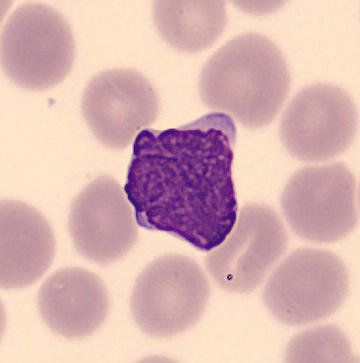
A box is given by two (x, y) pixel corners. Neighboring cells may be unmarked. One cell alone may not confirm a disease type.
Blood smear, cell morphology.
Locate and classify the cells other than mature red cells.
Sézary cell: (124, 113)-(239, 250)